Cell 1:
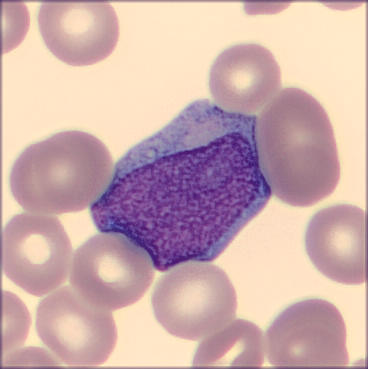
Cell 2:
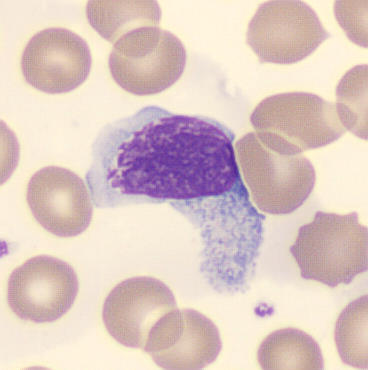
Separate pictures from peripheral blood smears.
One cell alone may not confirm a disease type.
Cell 1: myeloblast
Cell 2: hyperbasophilic/activated lymphocyte